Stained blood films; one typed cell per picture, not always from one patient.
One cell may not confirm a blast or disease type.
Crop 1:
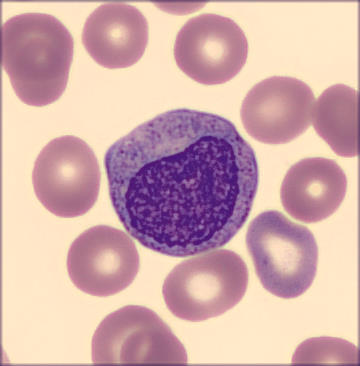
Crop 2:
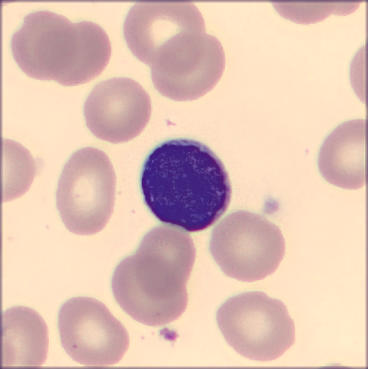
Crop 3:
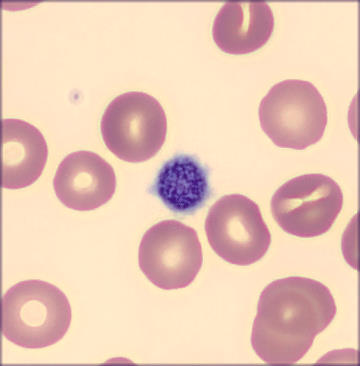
Crop 1: promyelocyte
Crop 2: chronic lymphocytic leukemia cell
Crop 3: giant platelet